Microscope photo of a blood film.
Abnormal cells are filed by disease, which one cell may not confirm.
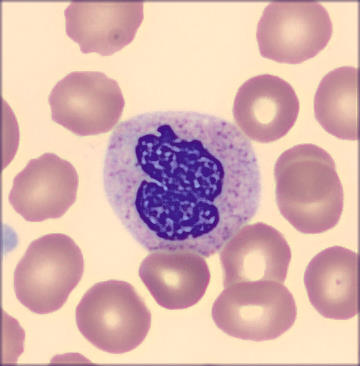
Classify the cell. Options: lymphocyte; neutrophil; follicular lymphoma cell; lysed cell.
This is a neutrophil.